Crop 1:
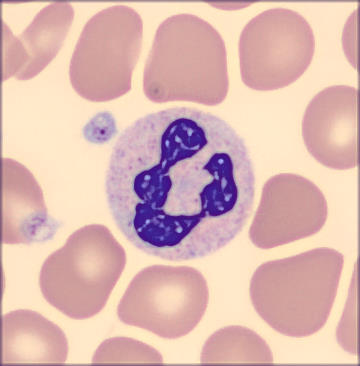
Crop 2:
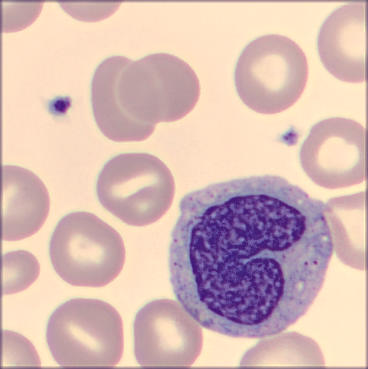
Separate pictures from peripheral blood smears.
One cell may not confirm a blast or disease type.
Crop 1: neutrophil
Crop 2: monocyte